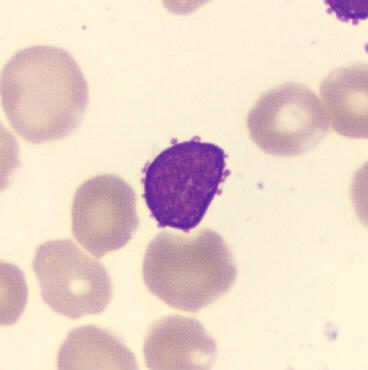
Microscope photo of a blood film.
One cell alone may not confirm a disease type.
Classified as a follicular lymphoma cell.